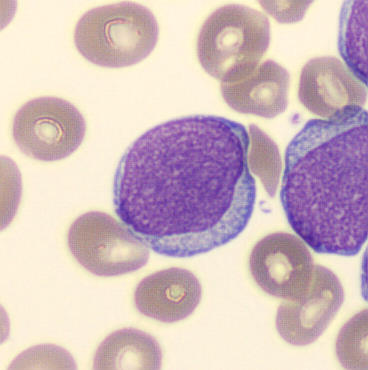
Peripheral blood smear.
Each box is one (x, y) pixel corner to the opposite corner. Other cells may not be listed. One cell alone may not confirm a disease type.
(109, 111) to (260, 260): monoblast
(284, 106) to (368, 220): monoblast